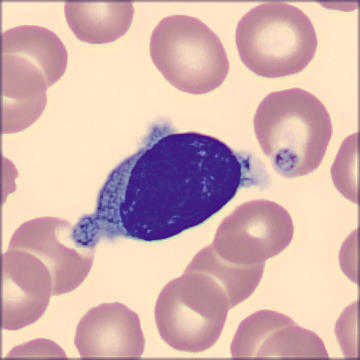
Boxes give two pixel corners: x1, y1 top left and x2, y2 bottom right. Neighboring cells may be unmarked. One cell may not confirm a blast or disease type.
Peripheral blood smear.
Sézary cell: x1=93 y1=120 x2=242 y2=243